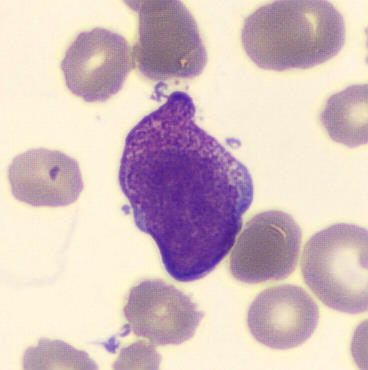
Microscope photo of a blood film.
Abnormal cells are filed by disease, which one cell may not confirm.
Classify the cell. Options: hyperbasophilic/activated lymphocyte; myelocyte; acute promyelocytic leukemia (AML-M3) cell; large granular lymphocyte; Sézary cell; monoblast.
Acute promyelocytic leukemia (AML-M3) cell.